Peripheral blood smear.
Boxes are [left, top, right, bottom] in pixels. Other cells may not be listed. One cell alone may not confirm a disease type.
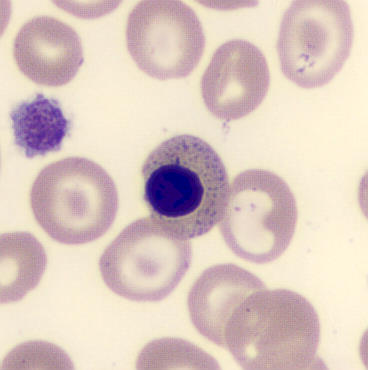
[140, 134, 230, 241]: erythroblast